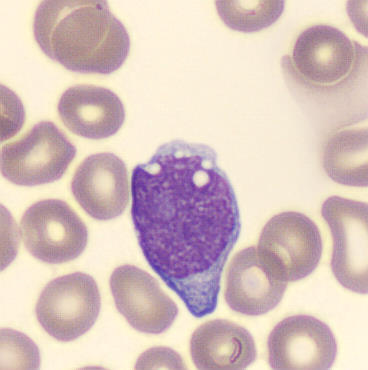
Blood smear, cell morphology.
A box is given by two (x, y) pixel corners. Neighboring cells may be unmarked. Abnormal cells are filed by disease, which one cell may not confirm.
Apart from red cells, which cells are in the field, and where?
Undifferentiated blast: (124, 138)-(245, 317)